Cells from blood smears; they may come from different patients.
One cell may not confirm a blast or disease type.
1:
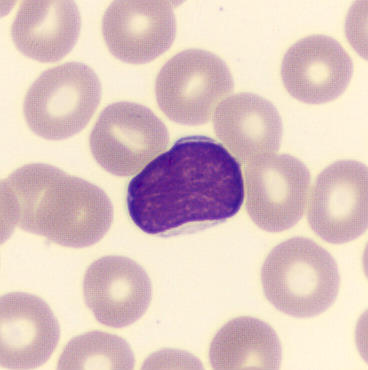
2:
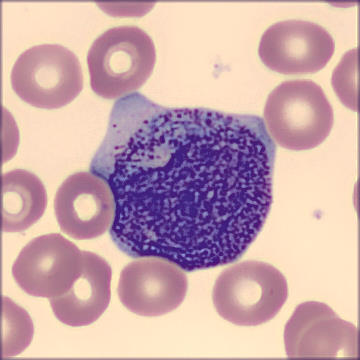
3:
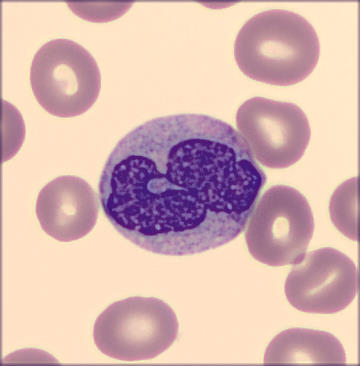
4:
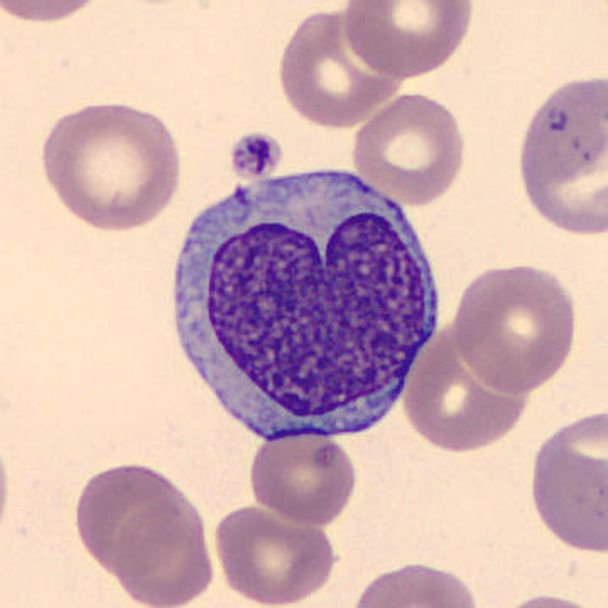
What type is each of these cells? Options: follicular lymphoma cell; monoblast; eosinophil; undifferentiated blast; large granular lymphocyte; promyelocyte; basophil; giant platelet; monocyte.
1: follicular lymphoma cell
2: promyelocyte
3: monocyte
4: monoblast